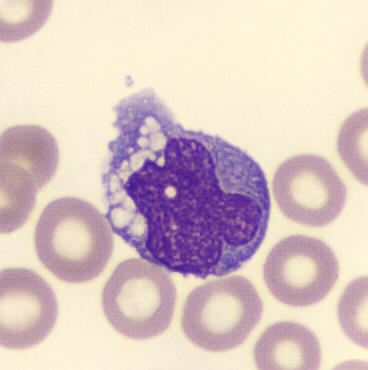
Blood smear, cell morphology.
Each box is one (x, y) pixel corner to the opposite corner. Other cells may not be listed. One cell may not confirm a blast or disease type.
(99, 96) to (270, 280): monocyte